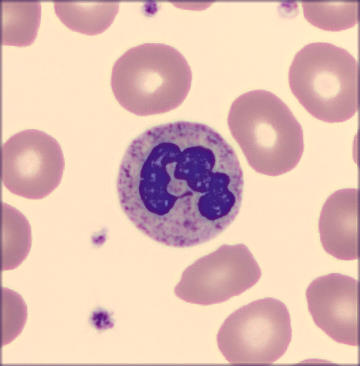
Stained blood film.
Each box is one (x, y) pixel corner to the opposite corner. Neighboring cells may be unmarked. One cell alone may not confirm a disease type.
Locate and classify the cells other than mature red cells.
Neutrophil: (115, 120) to (244, 248)